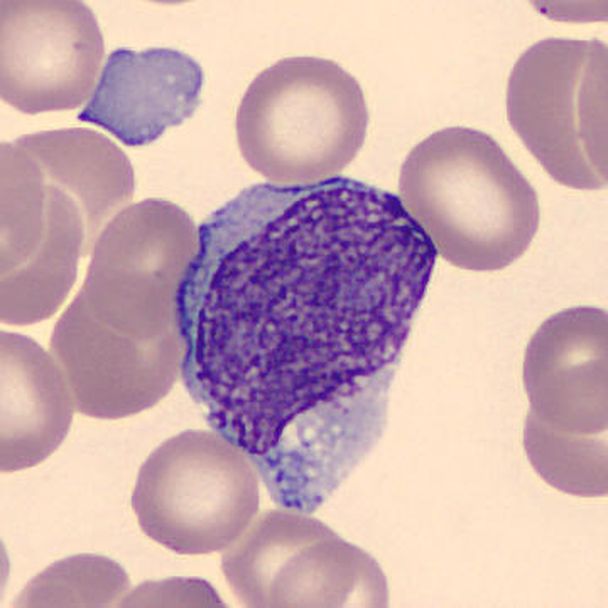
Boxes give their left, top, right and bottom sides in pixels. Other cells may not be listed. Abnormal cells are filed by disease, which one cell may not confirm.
Blood smear, cell morphology.
Monoblast: left=171, top=166, right=439, bottom=514